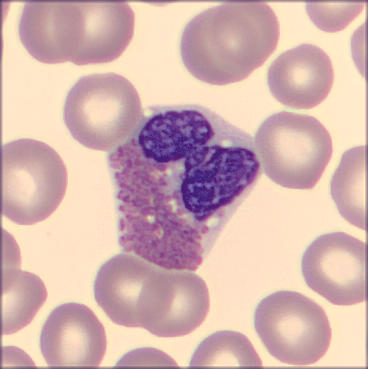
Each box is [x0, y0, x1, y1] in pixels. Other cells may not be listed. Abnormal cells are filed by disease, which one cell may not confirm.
Stained blood film.
Eosinophil: [105, 103, 261, 272]